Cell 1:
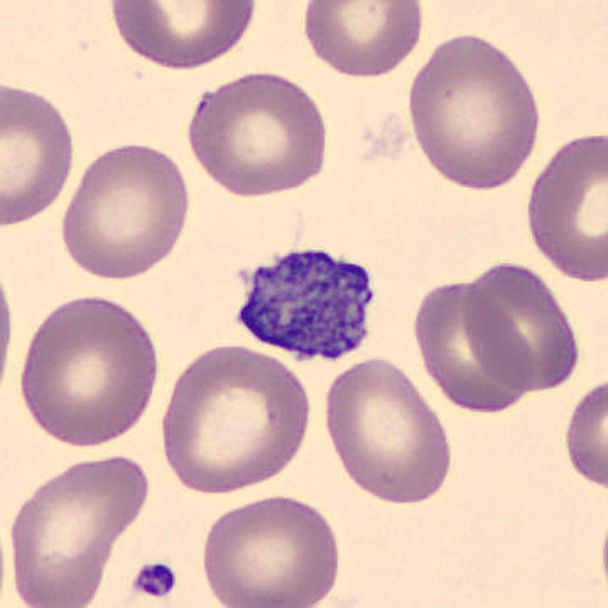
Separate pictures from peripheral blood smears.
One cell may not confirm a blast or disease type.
Giant platelet.
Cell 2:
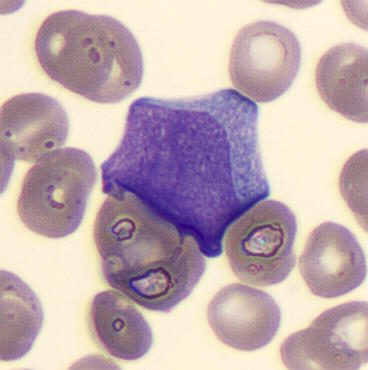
Myeloblast.
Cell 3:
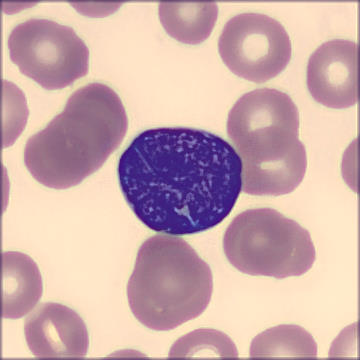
Undifferentiated blast.
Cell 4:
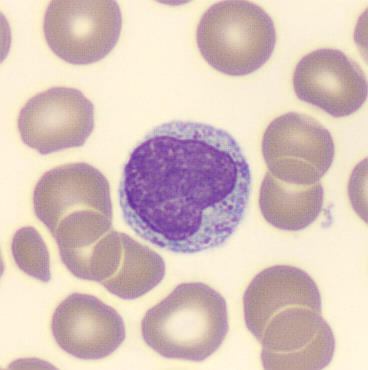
Large granular lymphocyte.